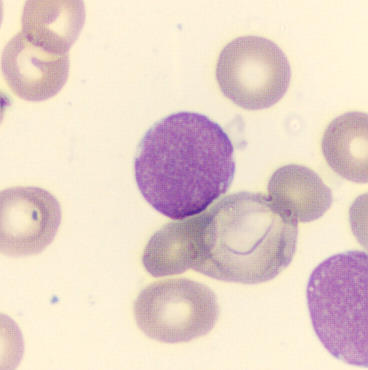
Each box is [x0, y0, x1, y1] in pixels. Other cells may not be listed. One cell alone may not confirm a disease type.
Microscope photo of a blood film.
Lymphoblast: [132, 107, 237, 219]